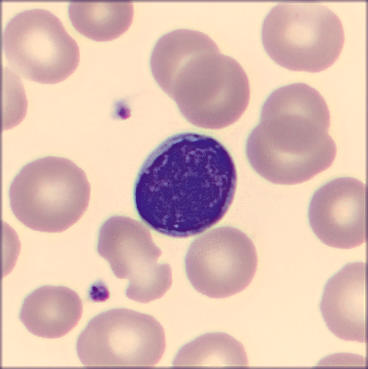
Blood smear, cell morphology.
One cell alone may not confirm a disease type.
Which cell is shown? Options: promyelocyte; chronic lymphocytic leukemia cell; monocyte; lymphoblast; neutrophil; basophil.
This is a chronic lymphocytic leukemia cell.